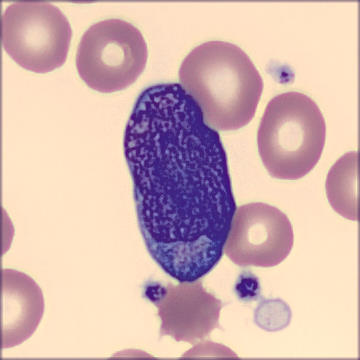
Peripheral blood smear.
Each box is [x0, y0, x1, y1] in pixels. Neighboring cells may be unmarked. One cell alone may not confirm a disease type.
Myeloblast: [124, 81, 237, 283]